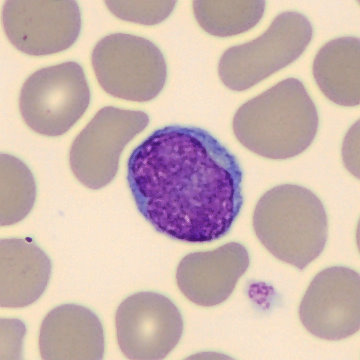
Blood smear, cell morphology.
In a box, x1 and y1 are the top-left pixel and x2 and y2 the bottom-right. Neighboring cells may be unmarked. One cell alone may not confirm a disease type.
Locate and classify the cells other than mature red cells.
Lymphocyte: x1=124 y1=120 x2=247 y2=247